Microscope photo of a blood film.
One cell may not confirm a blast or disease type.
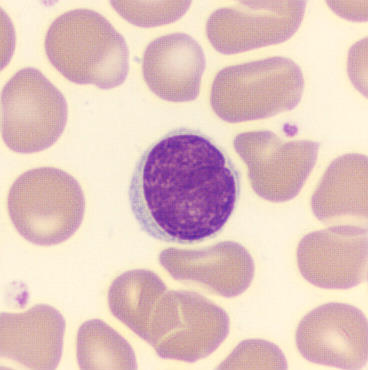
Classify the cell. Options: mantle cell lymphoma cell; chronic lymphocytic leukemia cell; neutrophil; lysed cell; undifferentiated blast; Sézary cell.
Sézary cell.